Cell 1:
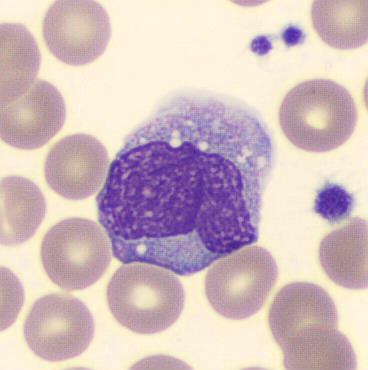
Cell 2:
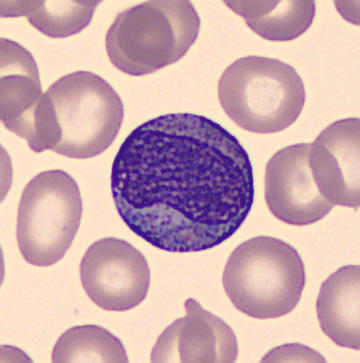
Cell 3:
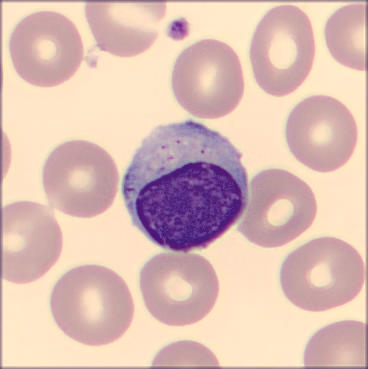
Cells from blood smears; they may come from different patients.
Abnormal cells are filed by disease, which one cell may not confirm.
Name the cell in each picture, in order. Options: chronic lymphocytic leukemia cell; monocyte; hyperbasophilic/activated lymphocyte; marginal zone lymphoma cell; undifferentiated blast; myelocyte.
Cell 1: monocyte
Cell 2: myelocyte
Cell 3: chronic lymphocytic leukemia cell